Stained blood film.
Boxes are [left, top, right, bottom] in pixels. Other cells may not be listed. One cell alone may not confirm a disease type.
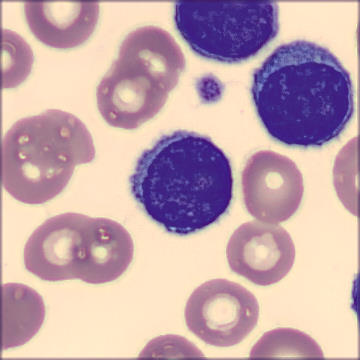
Lymphocyte: [129, 128, 235, 236]
Lymphocyte: [249, 38, 355, 150]